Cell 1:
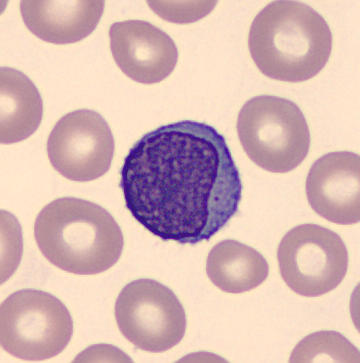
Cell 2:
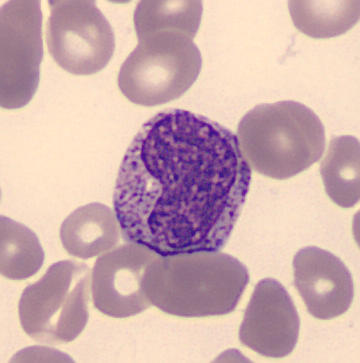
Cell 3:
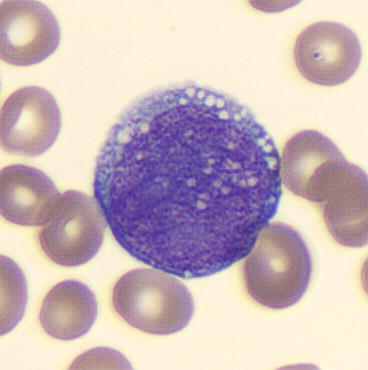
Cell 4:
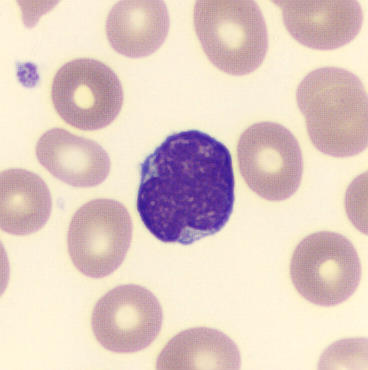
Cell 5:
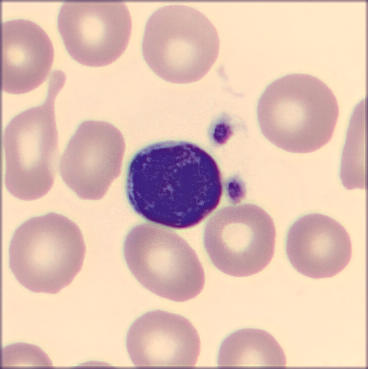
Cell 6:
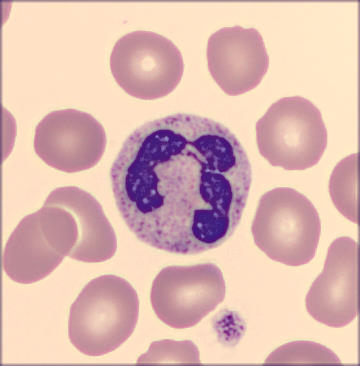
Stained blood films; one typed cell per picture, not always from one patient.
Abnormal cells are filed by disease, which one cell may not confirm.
Cell 1: hyperbasophilic/activated lymphocyte
Cell 2: metamyelocyte
Cell 3: monoblast
Cell 4: mantle cell lymphoma cell
Cell 5: chronic lymphocytic leukemia cell
Cell 6: neutrophil